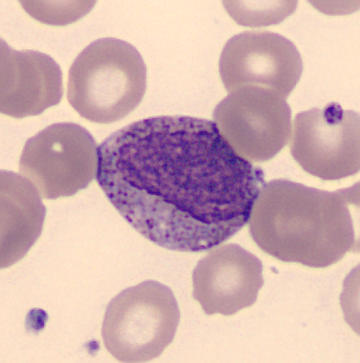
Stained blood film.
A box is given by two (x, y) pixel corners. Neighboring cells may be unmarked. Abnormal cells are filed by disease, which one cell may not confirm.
(94, 111)-(260, 256): myelocyte